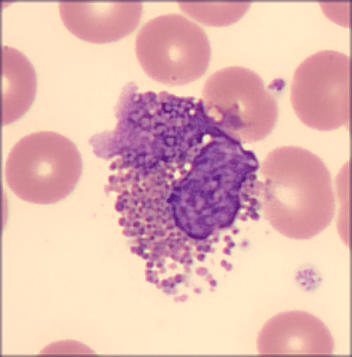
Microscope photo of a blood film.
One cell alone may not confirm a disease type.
Cell type: eosinophil.